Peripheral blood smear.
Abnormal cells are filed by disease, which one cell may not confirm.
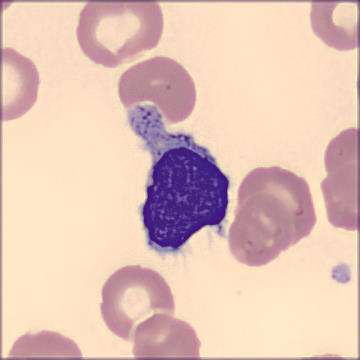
Large granular lymphocyte.